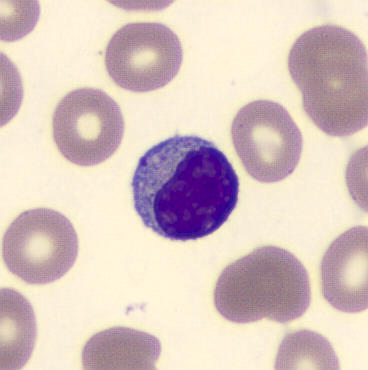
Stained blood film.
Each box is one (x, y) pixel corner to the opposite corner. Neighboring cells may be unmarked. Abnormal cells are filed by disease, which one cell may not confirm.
Lymphocyte: (128, 132) to (240, 242)